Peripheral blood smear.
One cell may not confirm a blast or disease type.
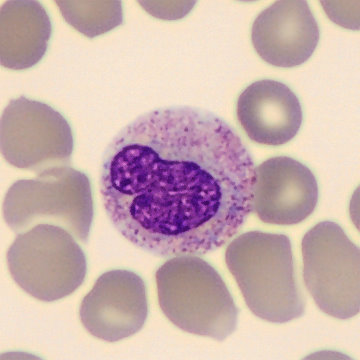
Cell type: neutrophil.